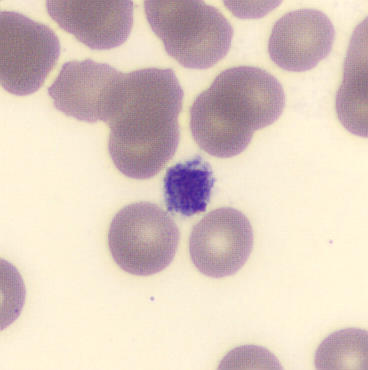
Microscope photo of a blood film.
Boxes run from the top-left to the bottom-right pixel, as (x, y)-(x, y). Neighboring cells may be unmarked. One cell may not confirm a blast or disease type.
(159, 157)-(219, 217): giant platelet